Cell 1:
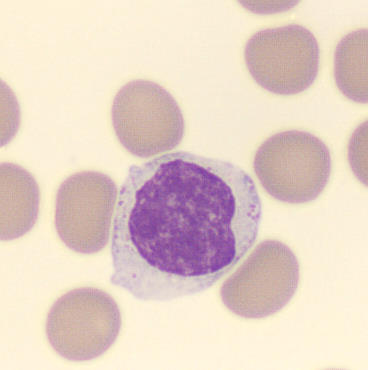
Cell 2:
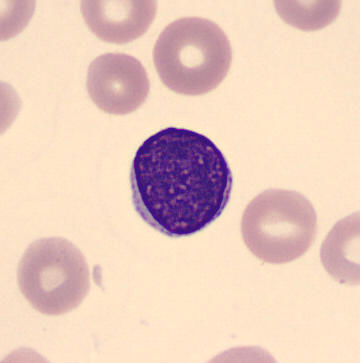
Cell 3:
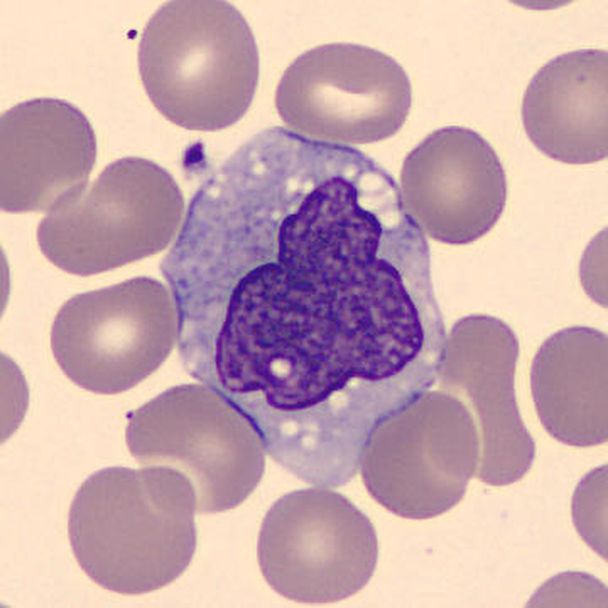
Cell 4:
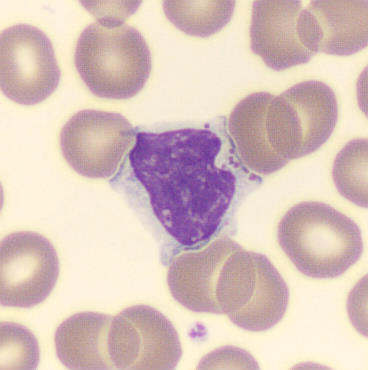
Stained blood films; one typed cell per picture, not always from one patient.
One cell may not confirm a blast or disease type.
Cell 1: large granular lymphocyte
Cell 2: lymphocyte
Cell 3: monocyte
Cell 4: large granular lymphocyte